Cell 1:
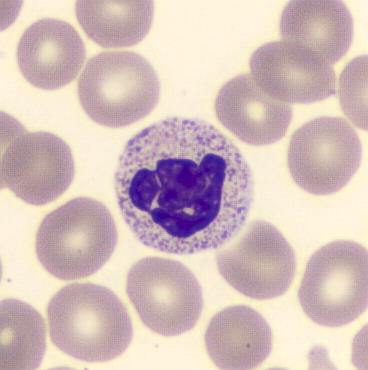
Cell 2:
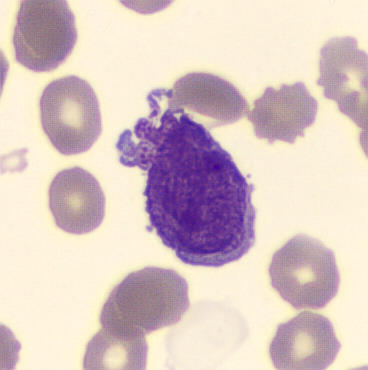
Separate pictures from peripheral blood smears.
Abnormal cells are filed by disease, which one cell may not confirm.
Cell 1: neutrophil
Cell 2: acute promyelocytic leukemia (AML-M3) cell